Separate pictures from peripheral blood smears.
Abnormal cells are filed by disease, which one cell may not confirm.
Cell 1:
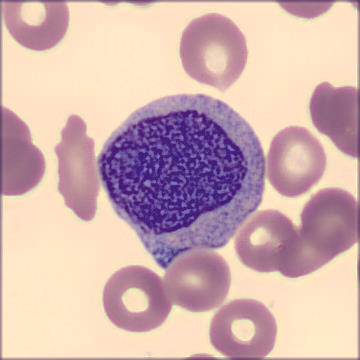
Acute promyelocytic leukemia (AML-M3) cell.
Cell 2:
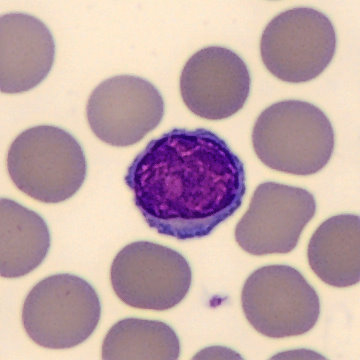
Lymphocyte.